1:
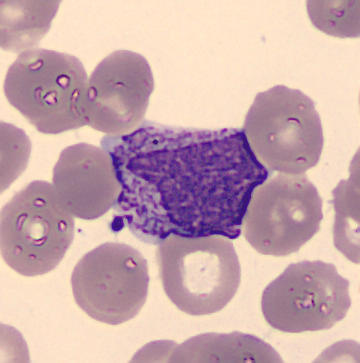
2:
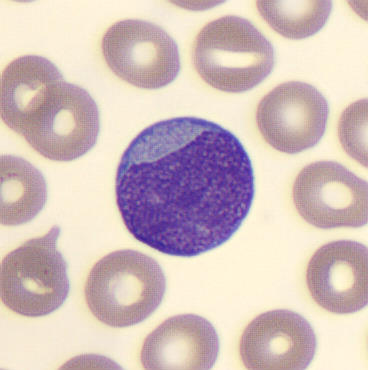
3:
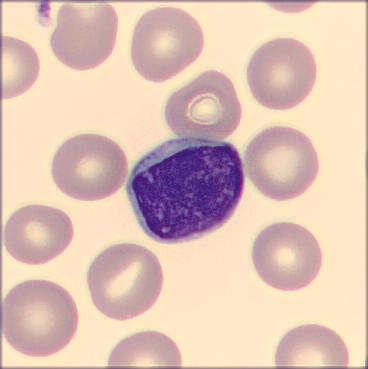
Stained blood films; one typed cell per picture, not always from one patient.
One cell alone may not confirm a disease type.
1: myelocyte
2: myeloblast
3: chronic lymphocytic leukemia cell